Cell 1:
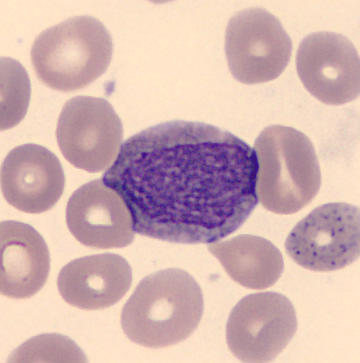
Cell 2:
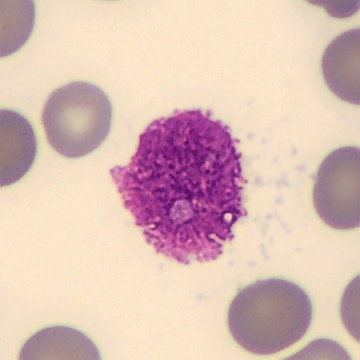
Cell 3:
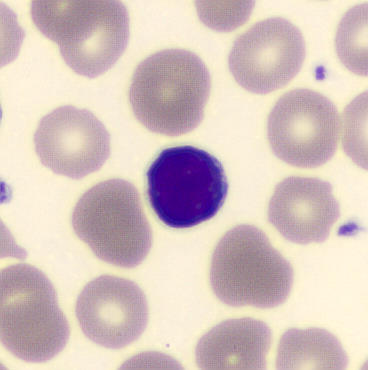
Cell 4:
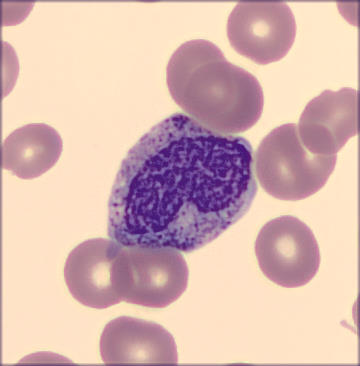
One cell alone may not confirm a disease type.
Stained blood films; one typed cell per picture, not always from one patient.
Cell 1: myelocyte
Cell 2: lysed cell
Cell 3: chronic lymphocytic leukemia cell
Cell 4: metamyelocyte